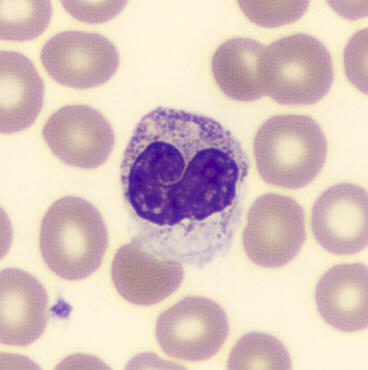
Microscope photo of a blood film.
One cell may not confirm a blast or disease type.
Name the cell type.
This is a neutrophil.